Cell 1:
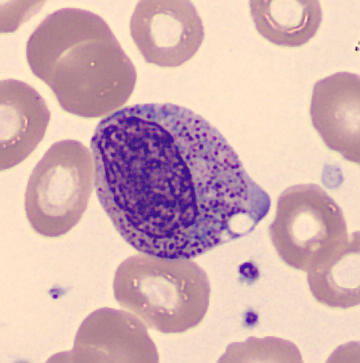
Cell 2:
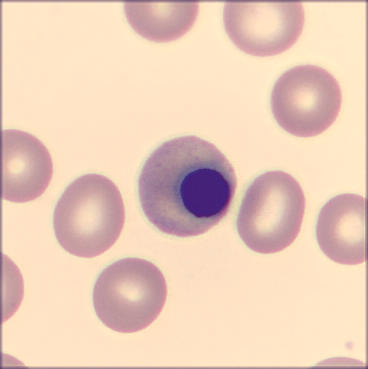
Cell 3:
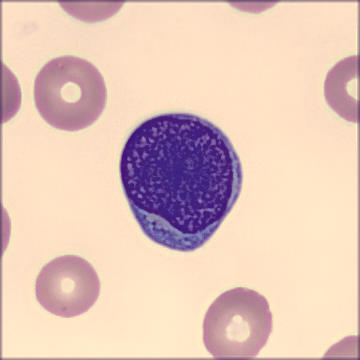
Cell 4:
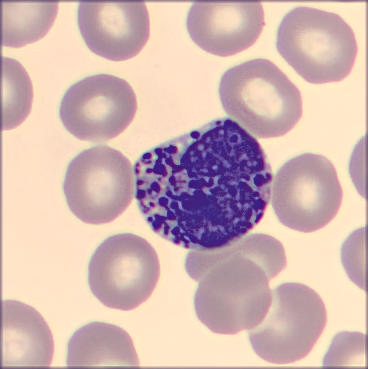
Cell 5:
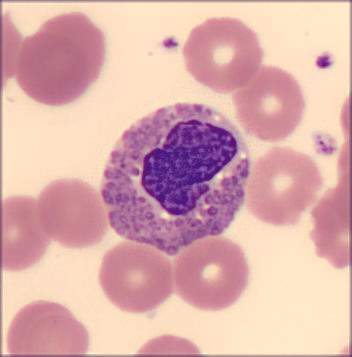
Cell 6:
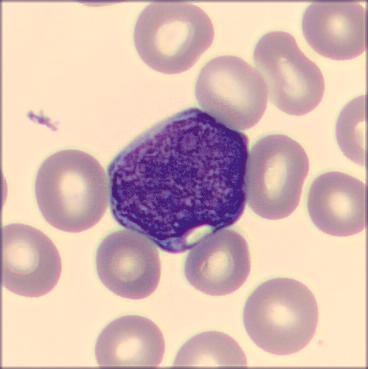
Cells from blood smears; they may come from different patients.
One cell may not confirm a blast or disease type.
Cell 1: promyelocyte
Cell 2: erythroblast
Cell 3: undifferentiated blast
Cell 4: basophil
Cell 5: eosinophil
Cell 6: myeloblast